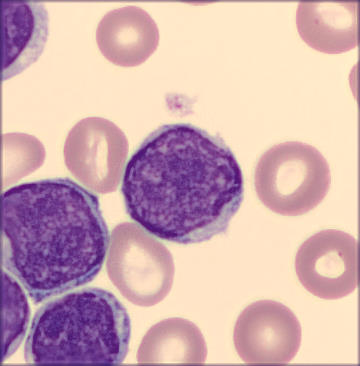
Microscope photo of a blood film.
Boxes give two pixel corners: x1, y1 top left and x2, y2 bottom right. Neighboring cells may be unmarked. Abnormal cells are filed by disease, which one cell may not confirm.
x1=0 y1=156 x2=95 y2=279: chronic lymphocytic leukemia cell
x1=26 y1=277 x2=135 y2=366: chronic lymphocytic leukemia cell
x1=120 y1=121 x2=245 y2=247: chronic lymphocytic leukemia cell
3 cells are marked: chronic lymphocytic leukemia cell (3).